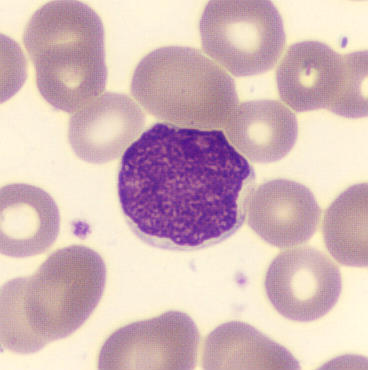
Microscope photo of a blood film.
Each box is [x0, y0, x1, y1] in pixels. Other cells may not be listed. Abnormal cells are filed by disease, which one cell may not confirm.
Myeloblast: [114, 119, 257, 253]